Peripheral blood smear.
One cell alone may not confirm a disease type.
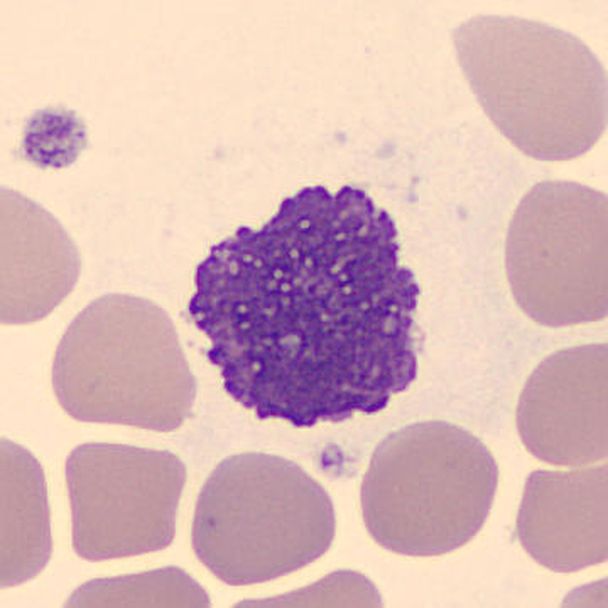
This is a lysed cell.